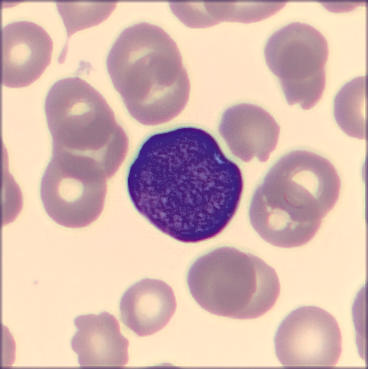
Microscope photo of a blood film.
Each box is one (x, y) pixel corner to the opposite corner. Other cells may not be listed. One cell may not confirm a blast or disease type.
Lymphoblast: (126, 125) to (243, 243)